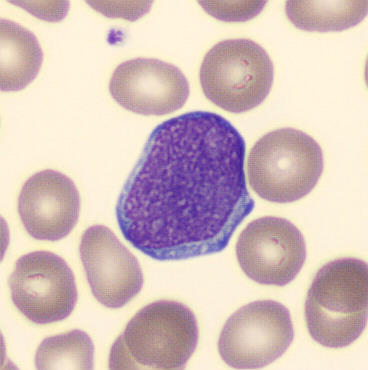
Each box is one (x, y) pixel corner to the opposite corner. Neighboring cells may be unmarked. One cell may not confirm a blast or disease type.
Stained blood film.
(113, 109) to (256, 263): myeloblast